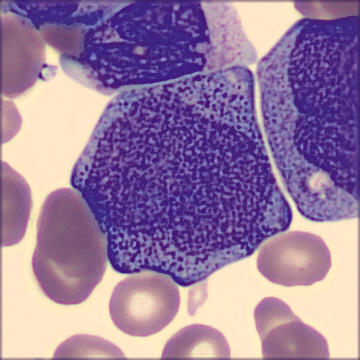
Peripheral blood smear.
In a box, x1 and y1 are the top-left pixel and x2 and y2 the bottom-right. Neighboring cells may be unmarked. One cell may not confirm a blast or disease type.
Acute promyelocytic leukemia (AML-M3) cell: x1=71 y1=57 x2=290 y2=336
Acute promyelocytic leukemia (AML-M3) cell: x1=263 y1=0 x2=346 y2=256